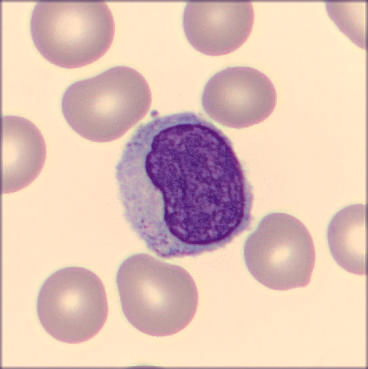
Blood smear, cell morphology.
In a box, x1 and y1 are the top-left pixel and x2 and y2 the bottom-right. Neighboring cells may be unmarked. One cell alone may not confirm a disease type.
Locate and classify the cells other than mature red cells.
Large granular lymphocyte: x1=115 y1=106 x2=252 y2=260